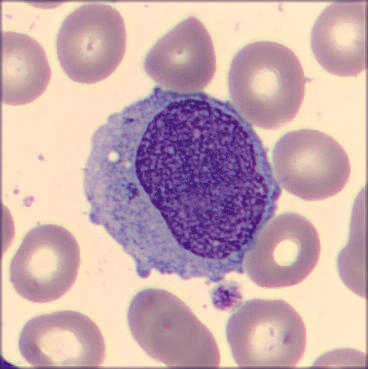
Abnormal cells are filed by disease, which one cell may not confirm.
Blood smear, cell morphology.
Monoblast.